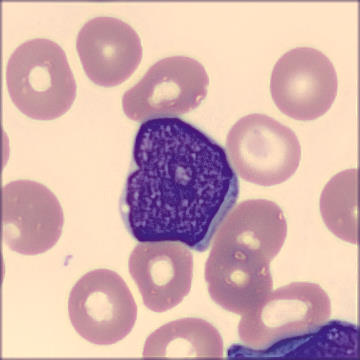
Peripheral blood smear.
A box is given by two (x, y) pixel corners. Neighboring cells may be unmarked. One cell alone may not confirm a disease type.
Undifferentiated blast: (119, 116)-(239, 253)